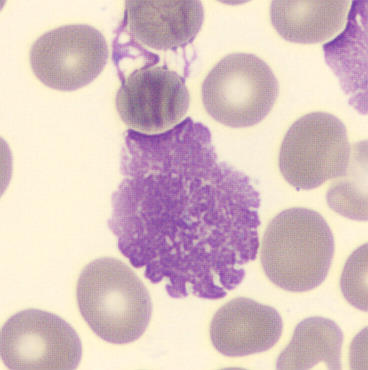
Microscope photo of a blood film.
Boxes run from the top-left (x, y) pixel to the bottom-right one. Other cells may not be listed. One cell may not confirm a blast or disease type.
Lysed cell: (108, 116) to (260, 298)